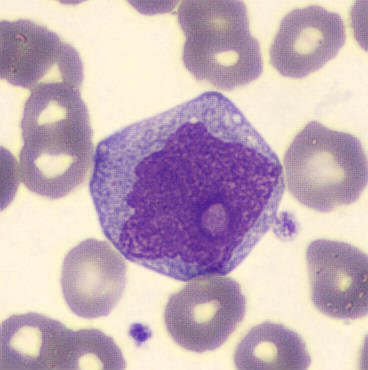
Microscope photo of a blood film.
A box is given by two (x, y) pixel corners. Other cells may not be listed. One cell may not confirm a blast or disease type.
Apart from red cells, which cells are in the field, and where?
Monoblast: (87, 91)-(287, 281)